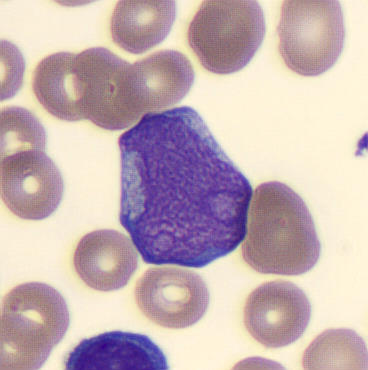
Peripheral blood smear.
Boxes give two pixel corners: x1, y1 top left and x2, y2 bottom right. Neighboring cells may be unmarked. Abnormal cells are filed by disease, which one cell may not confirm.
x1=113 y1=105 x2=256 y2=270: myeloblast